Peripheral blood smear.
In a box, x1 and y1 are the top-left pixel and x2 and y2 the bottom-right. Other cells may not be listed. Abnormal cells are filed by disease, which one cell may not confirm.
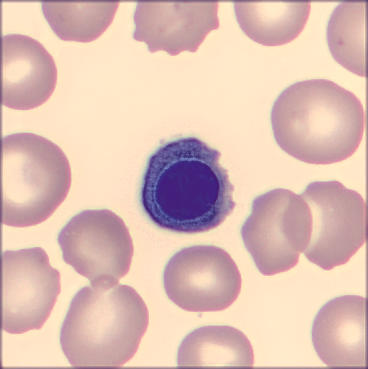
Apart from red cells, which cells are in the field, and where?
Erythroblast: x1=137 y1=134 x2=233 y2=235